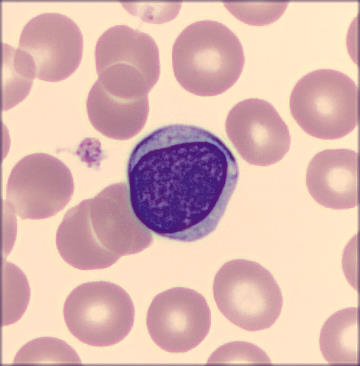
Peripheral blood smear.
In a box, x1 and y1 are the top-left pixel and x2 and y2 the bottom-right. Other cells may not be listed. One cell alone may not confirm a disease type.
Lymphocyte: x1=125 y1=121 x2=239 y2=242